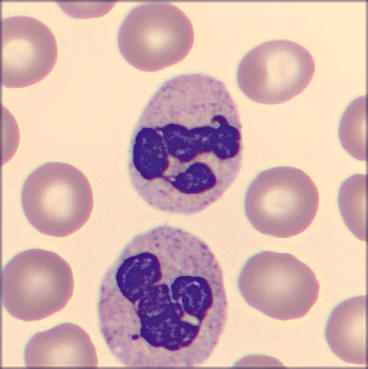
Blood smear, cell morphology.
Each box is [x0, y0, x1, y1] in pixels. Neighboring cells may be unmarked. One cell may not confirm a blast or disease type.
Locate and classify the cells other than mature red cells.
Neutrophil: [94, 225, 230, 368]
Neutrophil: [127, 71, 243, 215]